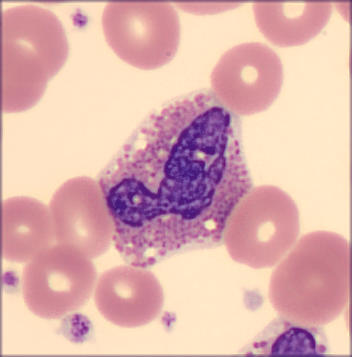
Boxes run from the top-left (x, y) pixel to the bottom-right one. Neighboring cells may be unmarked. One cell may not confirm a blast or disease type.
Stained blood film.
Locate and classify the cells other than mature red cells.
Eosinophil: (98, 87) to (251, 268)
Eosinophil: (219, 317) to (333, 357)